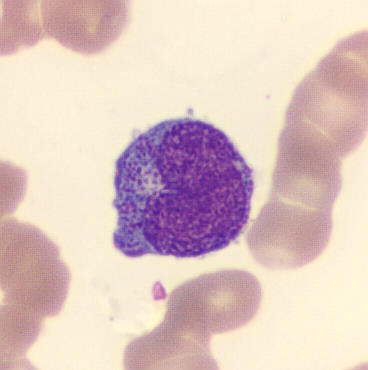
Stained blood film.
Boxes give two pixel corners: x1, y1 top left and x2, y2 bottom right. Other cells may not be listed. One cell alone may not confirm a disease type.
Acute promyelocytic leukemia (AML-M3) cell: x1=107 y1=114 x2=257 y2=262